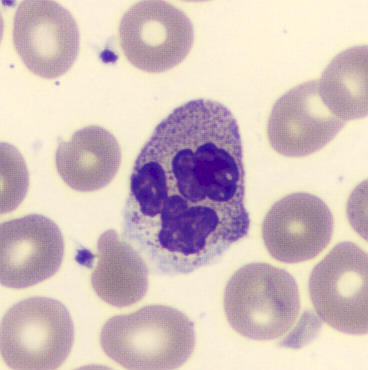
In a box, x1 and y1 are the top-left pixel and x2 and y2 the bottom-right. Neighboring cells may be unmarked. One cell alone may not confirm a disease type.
Microscope photo of a blood film.
x1=122 y1=99 x2=254 y2=276: neutrophil